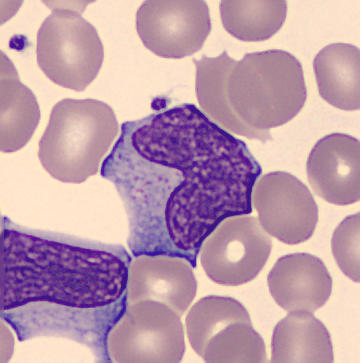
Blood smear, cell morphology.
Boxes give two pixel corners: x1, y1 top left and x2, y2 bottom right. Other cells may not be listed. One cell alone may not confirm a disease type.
Hyperbasophilic/activated lymphocyte: x1=2 y1=239 x2=149 y2=331
Large granular lymphocyte: x1=100 y1=87 x2=257 y2=248